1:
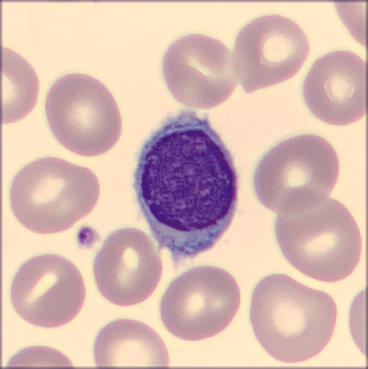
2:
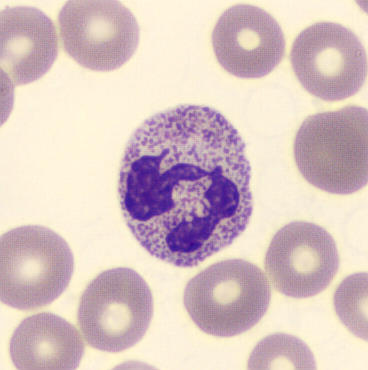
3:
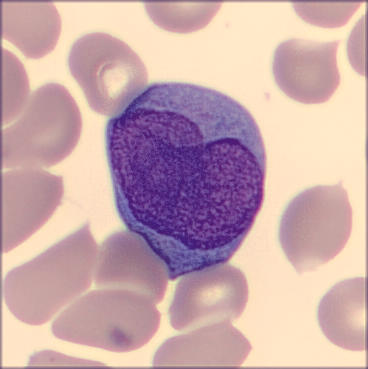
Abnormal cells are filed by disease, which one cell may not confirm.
Cells from blood smears; they may come from different patients.
1: marginal zone lymphoma cell
2: neutrophil
3: myeloblast